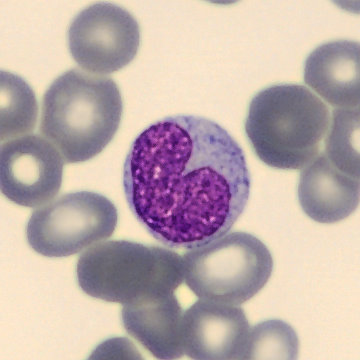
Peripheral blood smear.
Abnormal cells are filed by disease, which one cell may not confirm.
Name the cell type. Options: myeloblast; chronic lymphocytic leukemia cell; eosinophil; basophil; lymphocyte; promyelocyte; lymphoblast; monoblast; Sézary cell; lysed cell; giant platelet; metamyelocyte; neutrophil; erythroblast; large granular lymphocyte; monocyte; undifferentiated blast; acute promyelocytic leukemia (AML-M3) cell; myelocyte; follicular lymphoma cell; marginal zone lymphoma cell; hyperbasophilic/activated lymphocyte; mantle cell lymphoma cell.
This is a metamyelocyte.